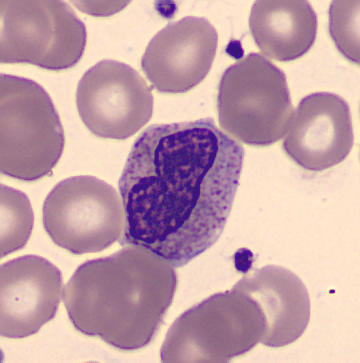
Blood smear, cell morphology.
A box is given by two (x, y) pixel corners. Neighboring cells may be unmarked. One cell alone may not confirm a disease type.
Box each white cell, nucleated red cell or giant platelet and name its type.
Metamyelocyte: (117, 118)-(244, 266)